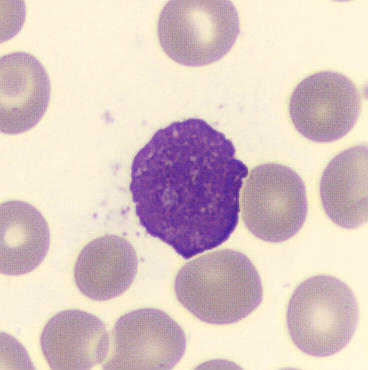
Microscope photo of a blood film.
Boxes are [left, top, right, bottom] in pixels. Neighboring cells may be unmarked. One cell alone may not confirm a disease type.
Lysed cell: [128, 116, 249, 260]